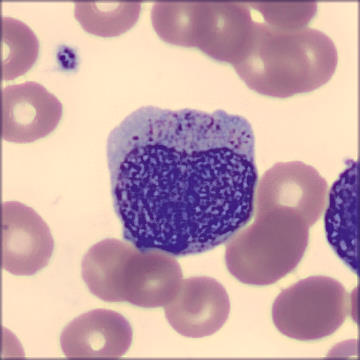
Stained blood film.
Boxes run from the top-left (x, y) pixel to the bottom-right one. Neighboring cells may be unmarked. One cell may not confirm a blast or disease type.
Acute promyelocytic leukemia (AML-M3) cell: (106, 105) to (259, 257)